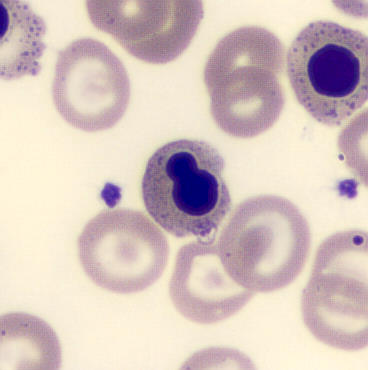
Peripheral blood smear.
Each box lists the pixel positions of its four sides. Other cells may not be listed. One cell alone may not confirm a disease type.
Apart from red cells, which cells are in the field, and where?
Erythroblast: left=141, top=136, right=231, bottom=238
Erythroblast: left=287, top=19, right=367, bottom=127